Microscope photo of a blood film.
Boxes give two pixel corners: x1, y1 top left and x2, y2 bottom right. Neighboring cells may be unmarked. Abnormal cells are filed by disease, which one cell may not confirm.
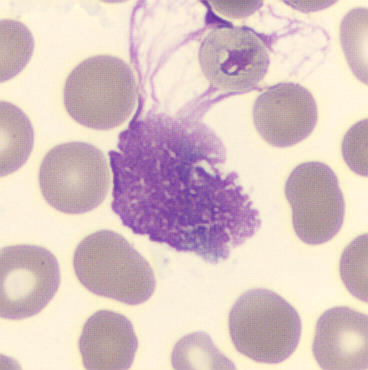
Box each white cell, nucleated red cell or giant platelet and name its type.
Lysed cell: x1=104 y1=111 x2=259 y2=265